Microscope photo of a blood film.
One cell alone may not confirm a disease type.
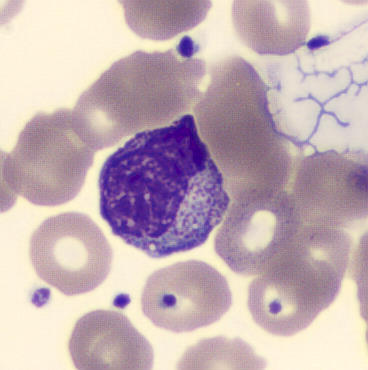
Myelocyte.